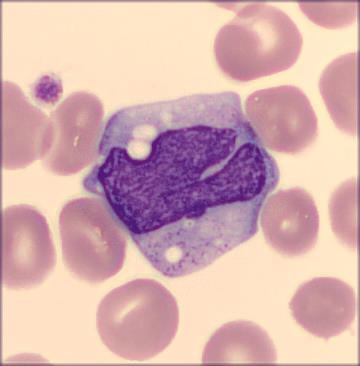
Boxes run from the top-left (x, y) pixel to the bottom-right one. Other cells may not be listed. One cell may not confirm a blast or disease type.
Microscope photo of a blood film.
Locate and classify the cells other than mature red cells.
Monocyte: (82, 89) to (282, 279)